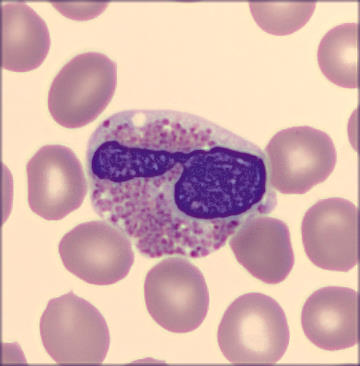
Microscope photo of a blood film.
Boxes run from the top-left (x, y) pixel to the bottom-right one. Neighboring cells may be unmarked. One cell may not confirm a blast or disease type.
(85, 104) to (269, 260): eosinophil